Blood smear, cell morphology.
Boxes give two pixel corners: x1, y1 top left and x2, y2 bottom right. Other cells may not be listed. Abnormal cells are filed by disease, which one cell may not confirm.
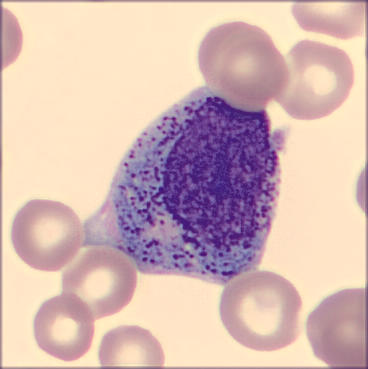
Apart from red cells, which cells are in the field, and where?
Promyelocyte: x1=100 y1=86 x2=280 y2=286